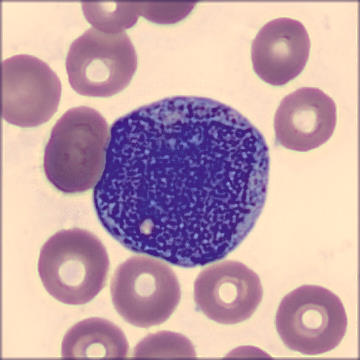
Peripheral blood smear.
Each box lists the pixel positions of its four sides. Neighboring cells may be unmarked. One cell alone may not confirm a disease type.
left=90, top=93, right=272, bottom=270: acute promyelocytic leukemia (AML-M3) cell